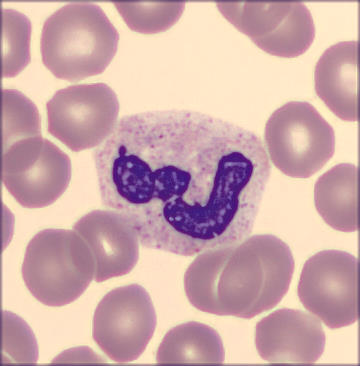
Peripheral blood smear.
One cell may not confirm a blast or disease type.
Neutrophil.